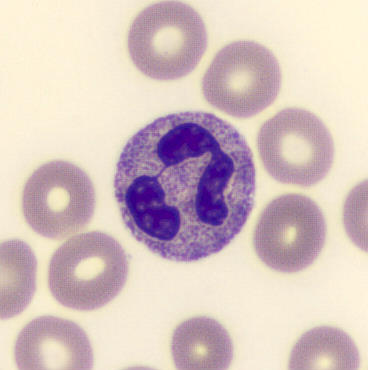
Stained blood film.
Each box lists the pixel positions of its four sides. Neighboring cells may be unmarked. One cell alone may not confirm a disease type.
Neutrophil: left=112, top=108, right=259, bottom=264